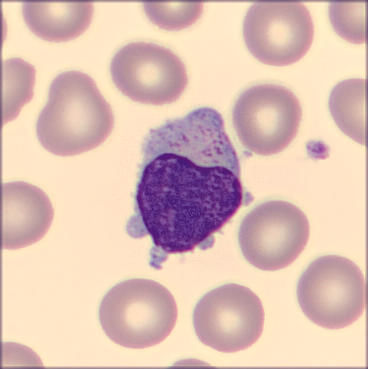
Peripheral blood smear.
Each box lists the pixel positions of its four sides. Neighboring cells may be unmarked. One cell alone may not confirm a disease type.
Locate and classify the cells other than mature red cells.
Large granular lymphocyte: left=128, top=106, right=244, bottom=259